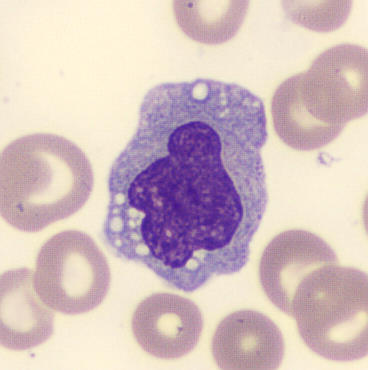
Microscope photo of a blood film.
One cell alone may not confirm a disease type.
Monocyte.